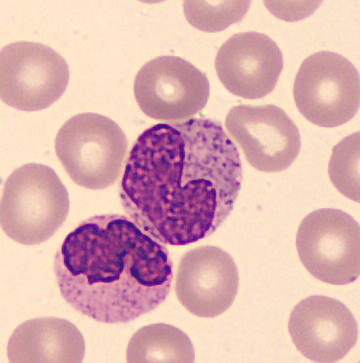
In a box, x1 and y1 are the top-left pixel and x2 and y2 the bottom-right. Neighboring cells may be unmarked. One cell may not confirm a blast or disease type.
Microscope photo of a blood film.
Metamyelocyte: x1=117 y1=116 x2=244 y2=246